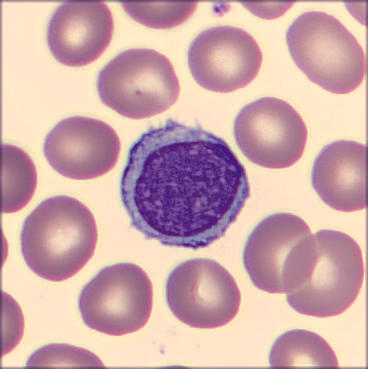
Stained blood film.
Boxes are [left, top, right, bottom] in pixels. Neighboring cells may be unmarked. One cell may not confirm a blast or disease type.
[119, 116, 249, 251]: lymphocyte